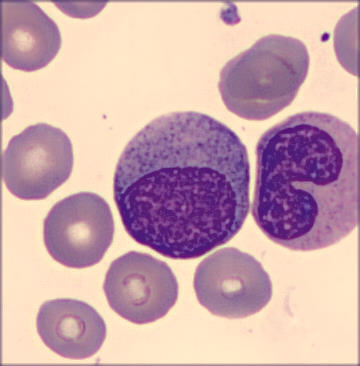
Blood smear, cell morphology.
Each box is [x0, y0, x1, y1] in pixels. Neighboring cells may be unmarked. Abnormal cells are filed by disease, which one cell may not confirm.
[111, 110, 253, 262]: myelocyte